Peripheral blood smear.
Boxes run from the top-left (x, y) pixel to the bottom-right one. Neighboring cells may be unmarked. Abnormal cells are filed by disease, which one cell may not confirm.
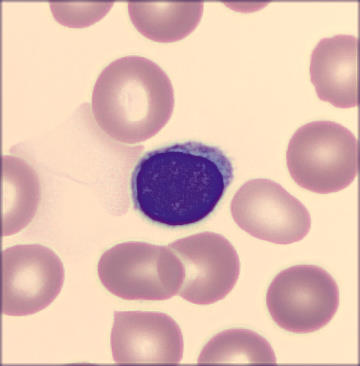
(129, 137) to (234, 226): lymphocyte